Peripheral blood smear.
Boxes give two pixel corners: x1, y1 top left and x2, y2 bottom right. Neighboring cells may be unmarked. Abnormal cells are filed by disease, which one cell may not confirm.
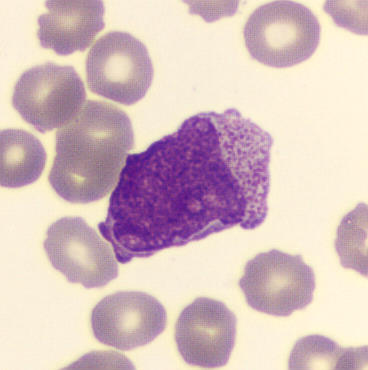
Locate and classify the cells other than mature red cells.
Acute promyelocytic leukemia (AML-M3) cell: x1=101 y1=105 x2=274 y2=260